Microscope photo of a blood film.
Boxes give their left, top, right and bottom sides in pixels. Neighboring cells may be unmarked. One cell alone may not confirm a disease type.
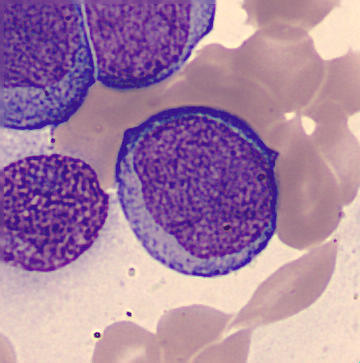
Monoblast: left=114, top=90, right=279, bottom=280